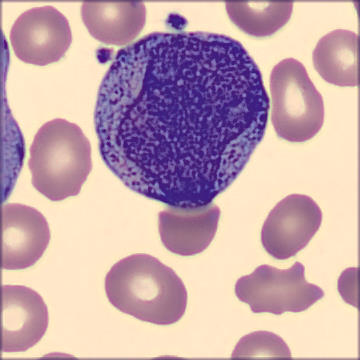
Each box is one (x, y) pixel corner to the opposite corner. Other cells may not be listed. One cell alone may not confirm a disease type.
Microscope photo of a blood film.
Acute promyelocytic leukemia (AML-M3) cell: (92, 29) to (268, 210)